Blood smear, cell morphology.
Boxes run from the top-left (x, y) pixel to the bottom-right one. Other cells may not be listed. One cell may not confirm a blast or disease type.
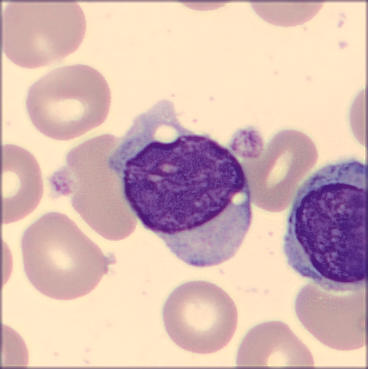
(111, 102) to (251, 269): chronic lymphocytic leukemia cell
(284, 145) to (368, 312): chronic lymphocytic leukemia cell